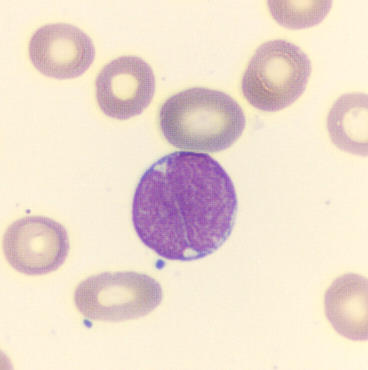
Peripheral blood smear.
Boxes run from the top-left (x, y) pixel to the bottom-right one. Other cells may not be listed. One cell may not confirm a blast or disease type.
Lymphoblast: (128, 148) to (241, 263)